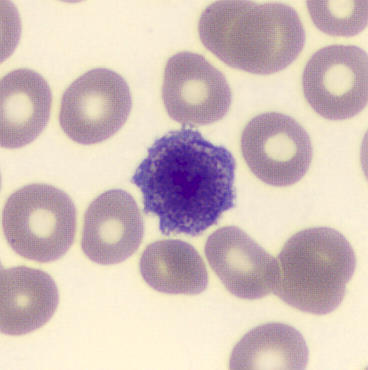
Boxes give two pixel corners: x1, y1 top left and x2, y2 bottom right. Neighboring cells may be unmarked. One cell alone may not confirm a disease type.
Blood smear, cell morphology.
Giant platelet: x1=132 y1=124 x2=239 y2=238